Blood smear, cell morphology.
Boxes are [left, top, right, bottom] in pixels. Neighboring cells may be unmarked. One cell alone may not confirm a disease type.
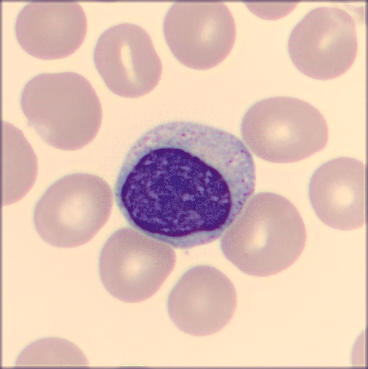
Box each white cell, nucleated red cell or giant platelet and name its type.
Large granular lymphocyte: [114, 118, 255, 250]